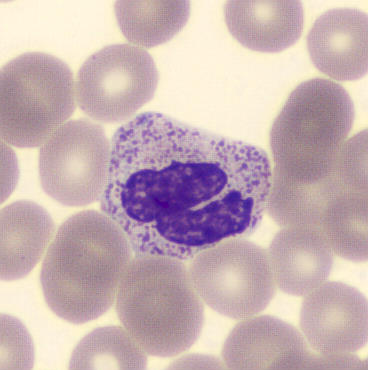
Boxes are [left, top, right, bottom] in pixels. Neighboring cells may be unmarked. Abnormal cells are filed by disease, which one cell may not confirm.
Blood smear, cell morphology.
Neutrophil: [101, 109, 272, 261]